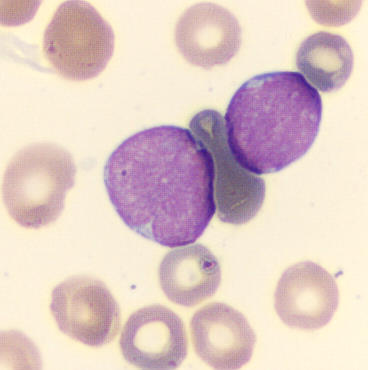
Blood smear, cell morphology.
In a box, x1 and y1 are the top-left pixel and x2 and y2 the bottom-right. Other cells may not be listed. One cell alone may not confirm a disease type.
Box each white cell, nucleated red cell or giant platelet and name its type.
Lymphoblast: x1=102 y1=121 x2=218 y2=248
Lymphoblast: x1=220 y1=66 x2=324 y2=176